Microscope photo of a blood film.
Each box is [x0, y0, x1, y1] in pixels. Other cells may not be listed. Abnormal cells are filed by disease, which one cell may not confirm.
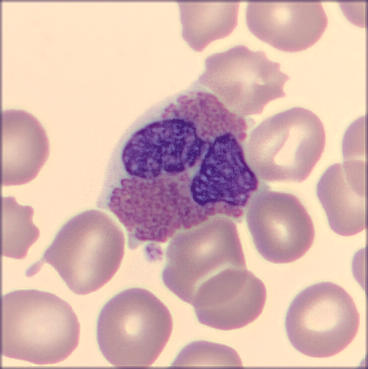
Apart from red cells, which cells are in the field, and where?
Eosinophil: [100, 89, 259, 245]